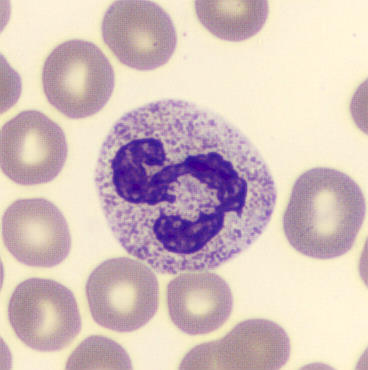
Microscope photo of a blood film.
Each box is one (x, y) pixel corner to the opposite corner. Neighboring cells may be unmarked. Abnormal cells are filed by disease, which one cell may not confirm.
Neutrophil: (91, 96) to (279, 277)